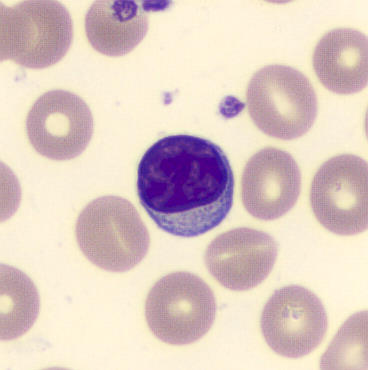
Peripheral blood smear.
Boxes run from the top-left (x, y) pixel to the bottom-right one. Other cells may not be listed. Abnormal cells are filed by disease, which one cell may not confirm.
(134, 132) to (237, 239): lymphocyte